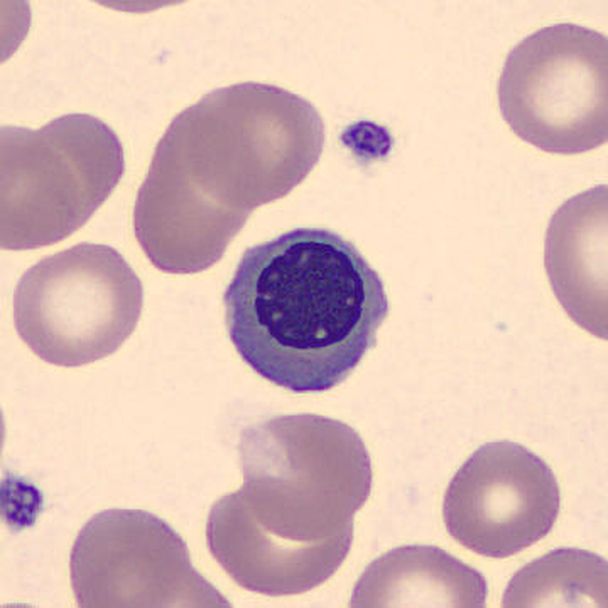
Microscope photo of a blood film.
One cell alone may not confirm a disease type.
This is an erythroblast.